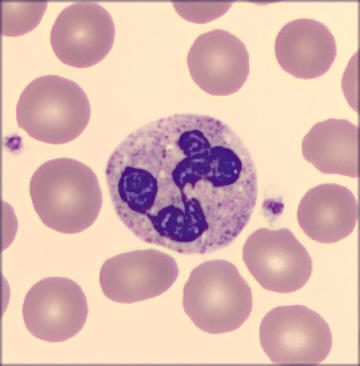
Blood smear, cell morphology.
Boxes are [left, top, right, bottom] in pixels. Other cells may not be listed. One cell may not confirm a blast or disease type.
[105, 112, 258, 258]: neutrophil